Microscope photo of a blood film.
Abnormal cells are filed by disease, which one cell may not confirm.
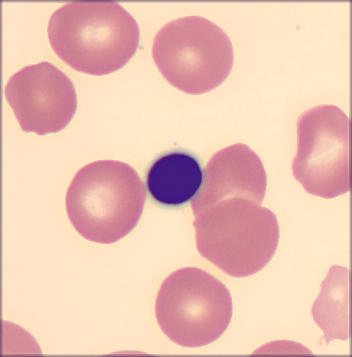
The cell is an erythroblast.